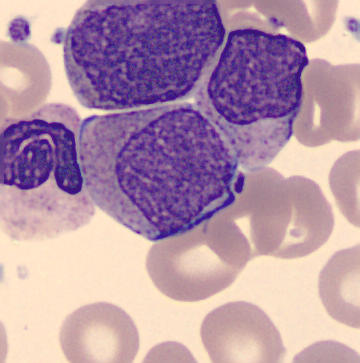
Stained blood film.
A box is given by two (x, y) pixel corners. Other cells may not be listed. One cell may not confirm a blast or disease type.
3 cells are marked: myelocyte (3).
(61, 0)-(226, 113): myelocyte
(79, 99)-(240, 241): myelocyte
(199, 9)-(308, 166): myelocyte